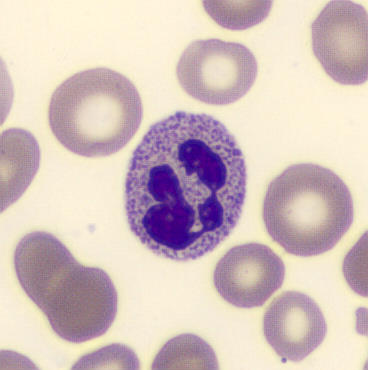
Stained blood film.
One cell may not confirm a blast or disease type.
Classified as a neutrophil.